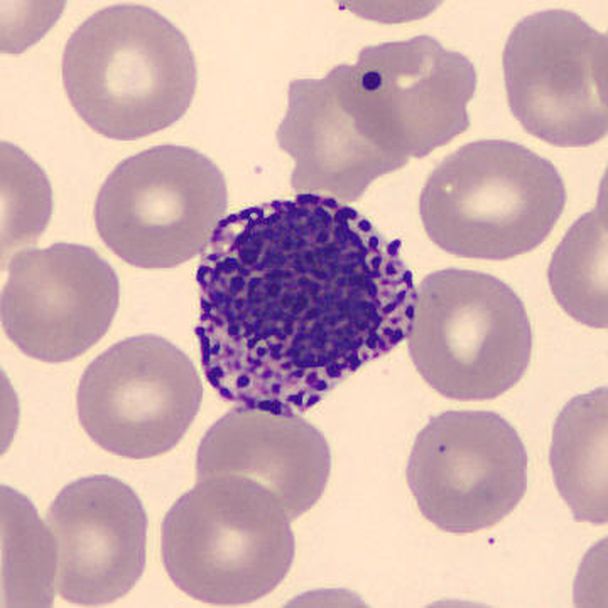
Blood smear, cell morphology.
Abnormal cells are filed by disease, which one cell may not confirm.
The cell is a basophil.